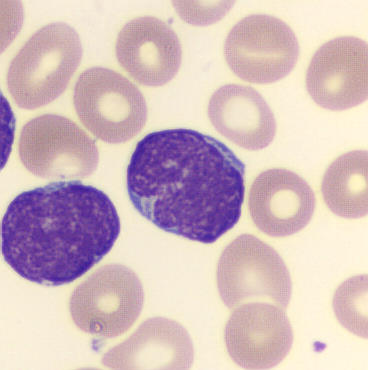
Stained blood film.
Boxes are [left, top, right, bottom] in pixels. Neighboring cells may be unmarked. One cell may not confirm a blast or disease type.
Mantle cell lymphoma cell: [2, 176, 121, 288]
Mantle cell lymphoma cell: [124, 123, 248, 244]